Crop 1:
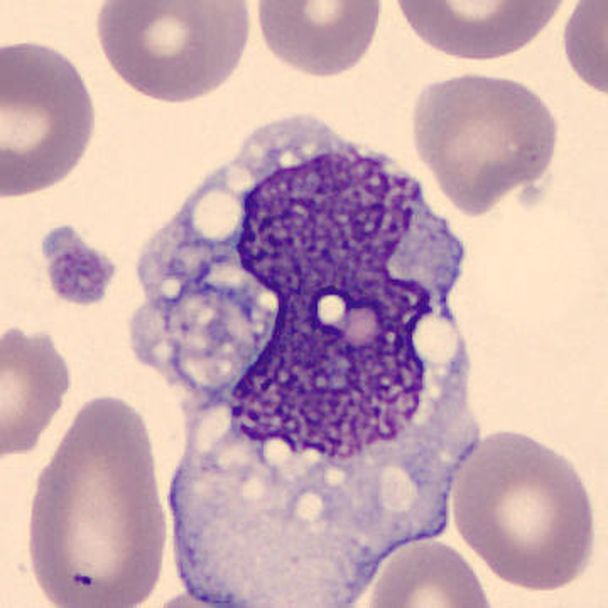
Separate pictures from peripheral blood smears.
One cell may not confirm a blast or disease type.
Monocyte.
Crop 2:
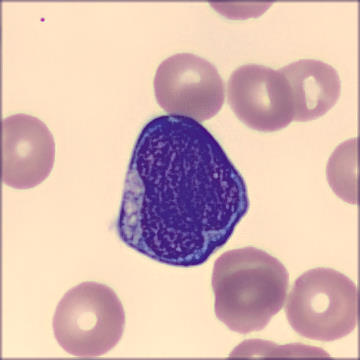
Undifferentiated blast.